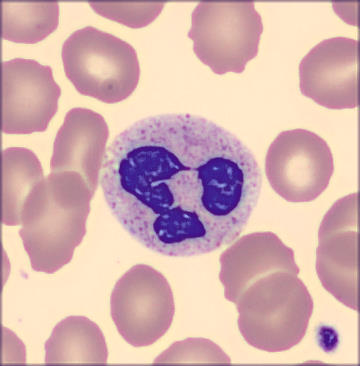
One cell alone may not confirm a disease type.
Stained blood film.
This is a neutrophil.